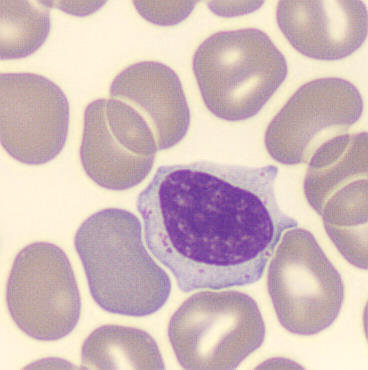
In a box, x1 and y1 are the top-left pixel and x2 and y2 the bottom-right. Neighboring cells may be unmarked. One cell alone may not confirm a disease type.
Blood smear, cell morphology.
Large granular lymphocyte: x1=136 y1=157 x2=282 y2=294